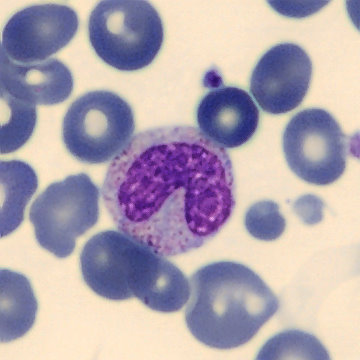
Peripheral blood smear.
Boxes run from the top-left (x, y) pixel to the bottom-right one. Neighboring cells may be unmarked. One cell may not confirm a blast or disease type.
Neutrophil: (102, 122) to (237, 255)